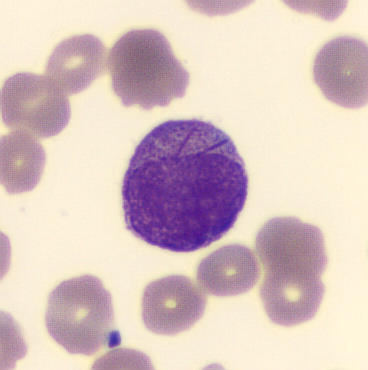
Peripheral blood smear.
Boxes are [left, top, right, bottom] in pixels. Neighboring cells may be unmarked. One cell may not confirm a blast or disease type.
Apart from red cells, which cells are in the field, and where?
Acute promyelocytic leukemia (AML-M3) cell: [119, 117, 252, 255]